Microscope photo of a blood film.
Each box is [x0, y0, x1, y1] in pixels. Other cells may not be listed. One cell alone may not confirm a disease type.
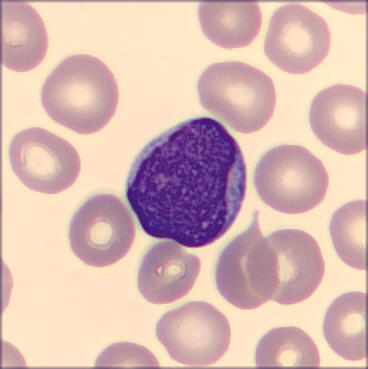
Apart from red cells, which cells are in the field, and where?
Lymphoblast: [124, 114, 248, 249]